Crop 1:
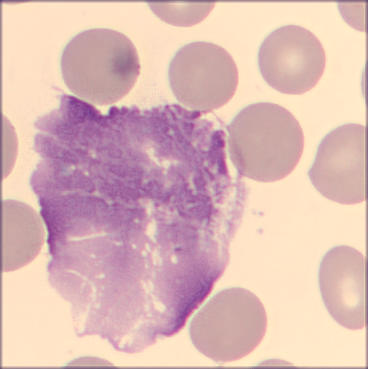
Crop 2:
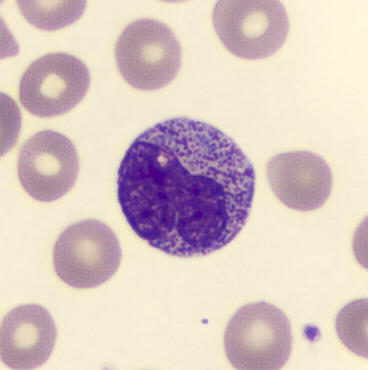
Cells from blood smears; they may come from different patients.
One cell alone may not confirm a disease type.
Crop 1: lysed cell
Crop 2: metamyelocyte